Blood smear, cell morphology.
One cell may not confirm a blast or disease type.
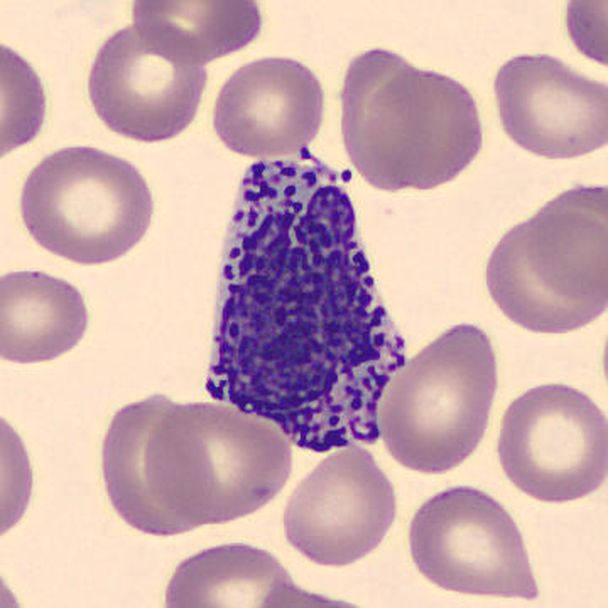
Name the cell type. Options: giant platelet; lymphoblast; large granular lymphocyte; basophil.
This is a basophil.